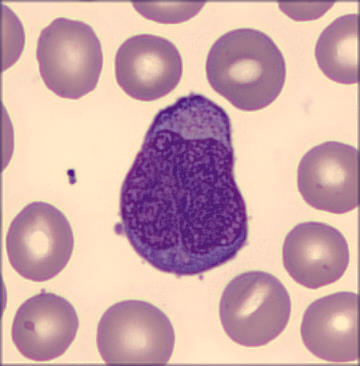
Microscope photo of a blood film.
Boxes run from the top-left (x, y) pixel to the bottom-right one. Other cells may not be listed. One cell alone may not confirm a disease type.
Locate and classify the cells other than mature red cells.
Acute promyelocytic leukemia (AML-M3) cell: (115, 92) to (252, 276)